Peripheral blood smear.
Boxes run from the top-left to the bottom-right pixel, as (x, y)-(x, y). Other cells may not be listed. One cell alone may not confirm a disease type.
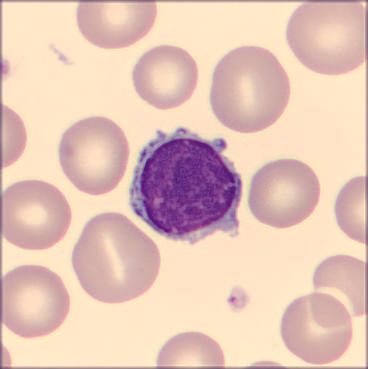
(128, 126)-(242, 245): lymphocyte